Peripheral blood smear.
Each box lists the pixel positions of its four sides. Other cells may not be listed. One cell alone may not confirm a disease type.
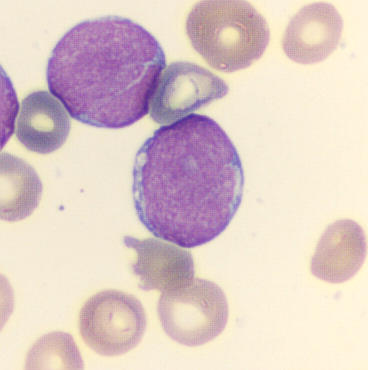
Lymphoblast: left=46, top=13, right=165, bottom=129
Lymphoblast: left=128, top=114, right=247, bottom=249